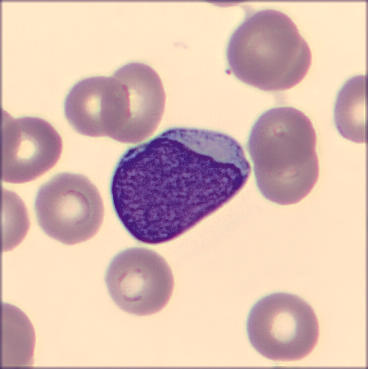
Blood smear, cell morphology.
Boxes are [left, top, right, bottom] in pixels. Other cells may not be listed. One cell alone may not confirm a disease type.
Undifferentiated blast: [109, 124, 248, 246]